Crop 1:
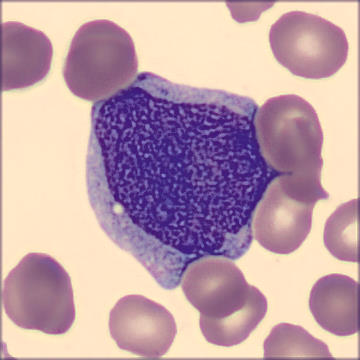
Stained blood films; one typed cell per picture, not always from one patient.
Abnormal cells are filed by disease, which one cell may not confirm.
Acute promyelocytic leukemia (AML-M3) cell.
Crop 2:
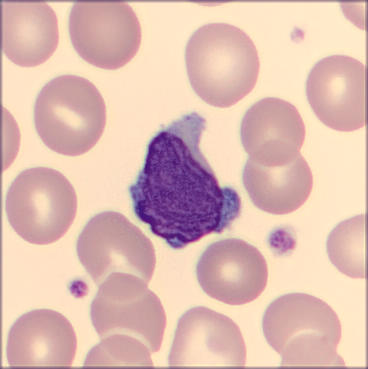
Sézary cell.
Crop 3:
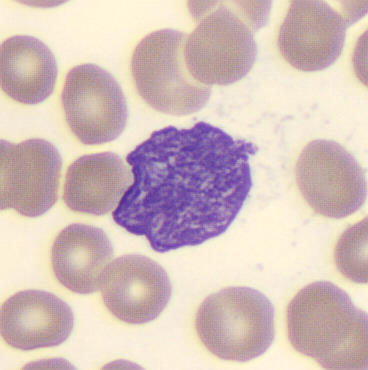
Lysed cell.
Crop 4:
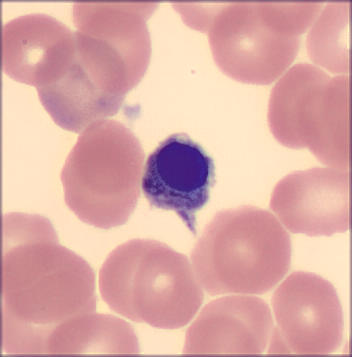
Erythroblast.